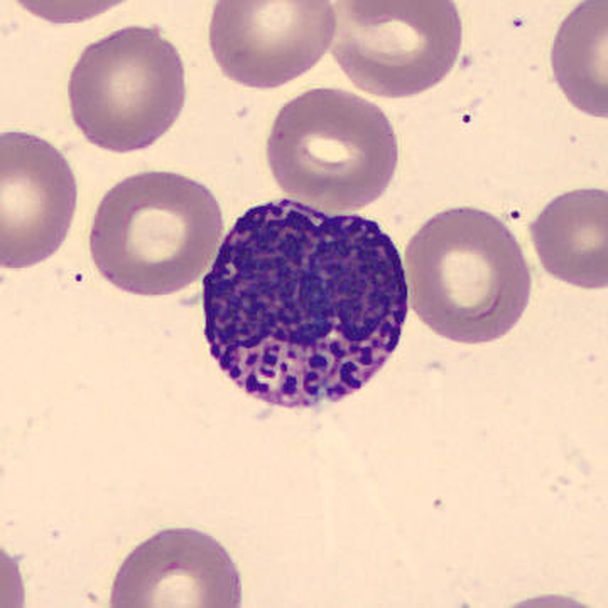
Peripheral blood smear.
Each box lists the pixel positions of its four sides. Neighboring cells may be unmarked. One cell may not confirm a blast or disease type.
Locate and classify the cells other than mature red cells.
Basophil: left=200, top=195, right=412, bottom=412